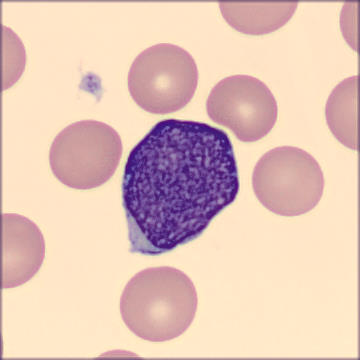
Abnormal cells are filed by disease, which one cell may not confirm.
Microscope photo of a blood film.
Undifferentiated blast.